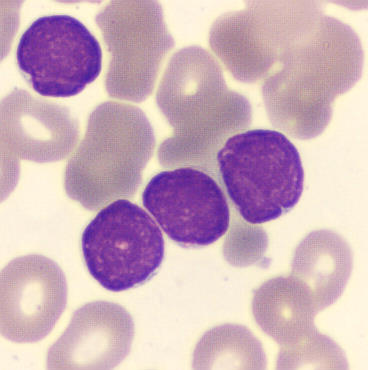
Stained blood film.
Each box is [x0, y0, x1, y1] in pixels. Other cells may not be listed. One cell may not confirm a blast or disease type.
4 cells are marked: follicular lymphoma cell (4).
[0, 5, 107, 107]: follicular lymphoma cell
[79, 198, 165, 292]: follicular lymphoma cell
[142, 168, 229, 248]: follicular lymphoma cell
[216, 127, 307, 222]: follicular lymphoma cell